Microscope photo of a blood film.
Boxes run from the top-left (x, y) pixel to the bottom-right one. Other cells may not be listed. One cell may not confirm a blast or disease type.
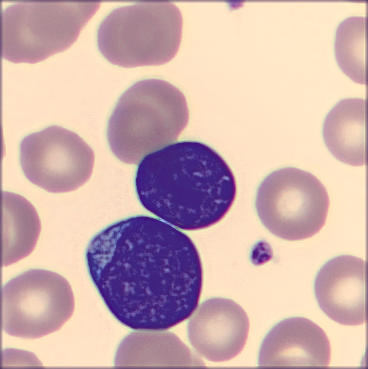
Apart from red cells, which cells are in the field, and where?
Lymphoblast: (84, 212) to (204, 330)
Lymphoblast: (133, 137) to (237, 230)